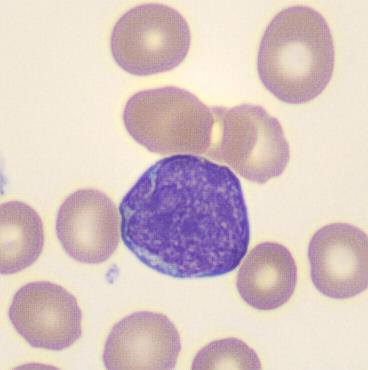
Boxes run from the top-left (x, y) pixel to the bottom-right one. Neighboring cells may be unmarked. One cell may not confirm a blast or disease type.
Stained blood film.
(110, 149) to (254, 283): undifferentiated blast